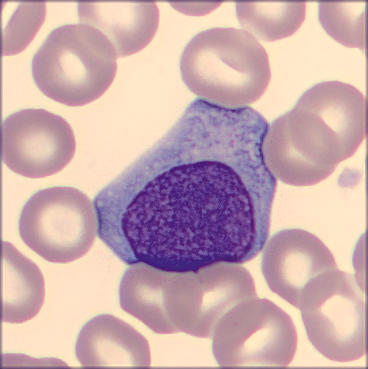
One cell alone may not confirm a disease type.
Blood smear, cell morphology.
Hyperbasophilic/activated lymphocyte.